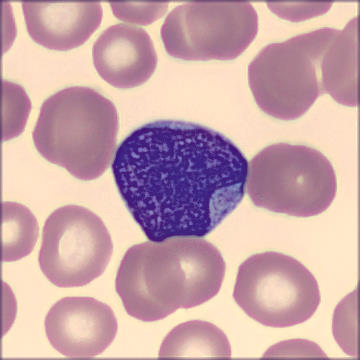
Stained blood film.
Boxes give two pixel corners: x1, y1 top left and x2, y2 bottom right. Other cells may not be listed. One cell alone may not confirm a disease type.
x1=112 y1=115 x2=248 y2=243: undifferentiated blast